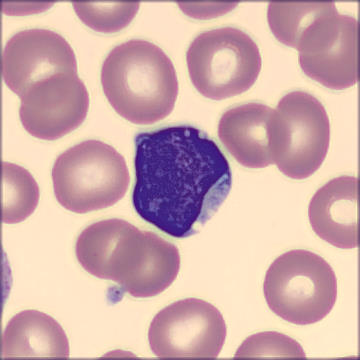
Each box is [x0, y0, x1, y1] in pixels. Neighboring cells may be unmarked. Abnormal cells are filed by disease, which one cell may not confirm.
Blood smear, cell morphology.
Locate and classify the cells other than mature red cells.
Chronic lymphocytic leukemia cell: [130, 120, 233, 238]